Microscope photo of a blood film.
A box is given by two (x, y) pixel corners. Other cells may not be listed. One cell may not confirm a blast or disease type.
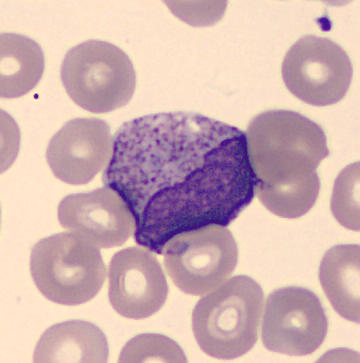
Metamyelocyte: (101, 105)-(257, 252)